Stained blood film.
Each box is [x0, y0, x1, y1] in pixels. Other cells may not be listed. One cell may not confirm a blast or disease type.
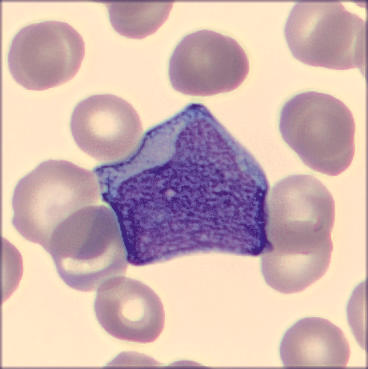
Myeloblast: [95, 100, 268, 266]